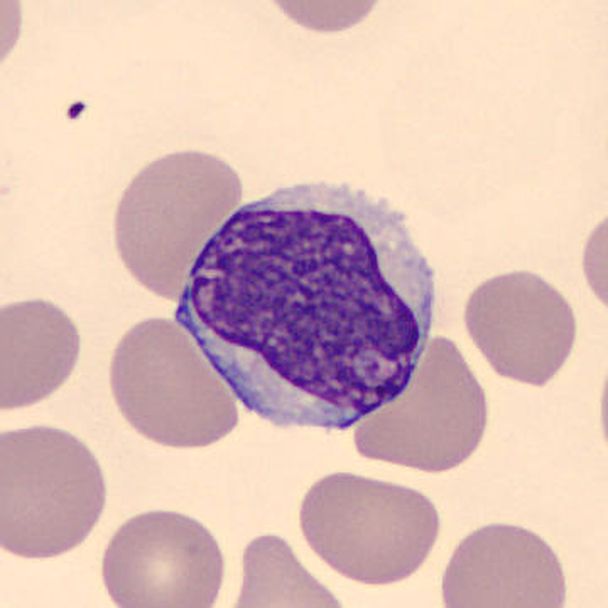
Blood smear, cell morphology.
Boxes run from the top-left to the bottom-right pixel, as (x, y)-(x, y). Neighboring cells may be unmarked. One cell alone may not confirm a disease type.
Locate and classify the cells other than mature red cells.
Marginal zone lymphoma cell: (175, 179)-(436, 432)